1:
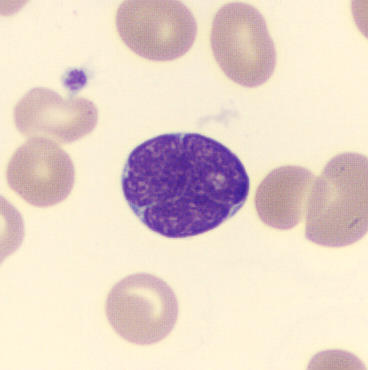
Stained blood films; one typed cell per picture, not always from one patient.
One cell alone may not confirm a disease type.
Mantle cell lymphoma cell.
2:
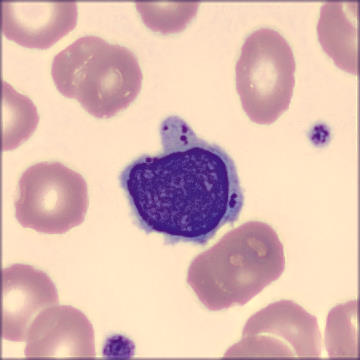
Large granular lymphocyte.